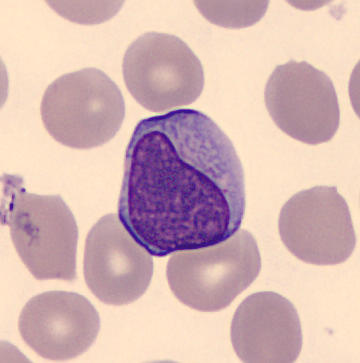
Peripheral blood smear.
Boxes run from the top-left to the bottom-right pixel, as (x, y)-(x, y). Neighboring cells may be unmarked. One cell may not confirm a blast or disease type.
Hyperbasophilic/activated lymphocyte: (116, 107)-(248, 257)